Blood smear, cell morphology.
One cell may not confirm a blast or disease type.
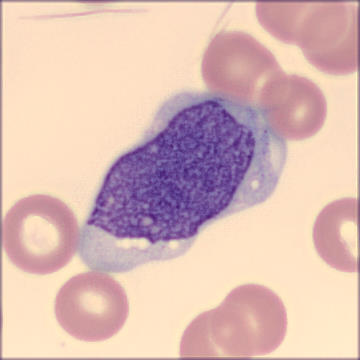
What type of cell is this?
Monoblast.